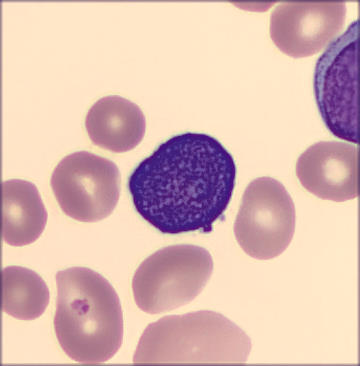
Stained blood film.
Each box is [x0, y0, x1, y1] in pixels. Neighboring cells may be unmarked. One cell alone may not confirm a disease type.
Lymphoblast: [126, 129, 237, 237]